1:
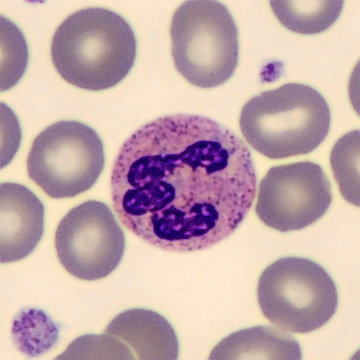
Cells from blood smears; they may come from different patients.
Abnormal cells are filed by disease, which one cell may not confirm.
Neutrophil.
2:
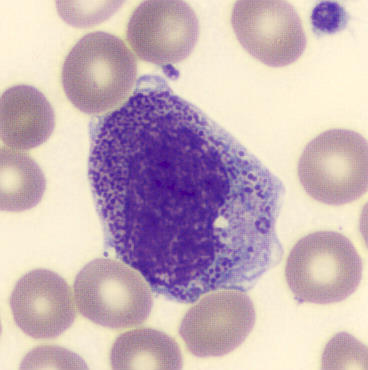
Promyelocyte.
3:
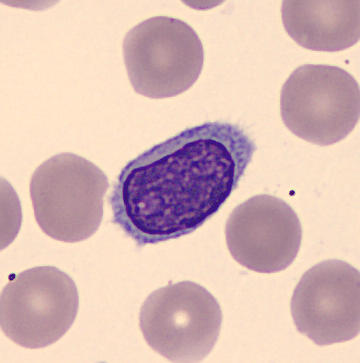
Chronic lymphocytic leukemia cell.